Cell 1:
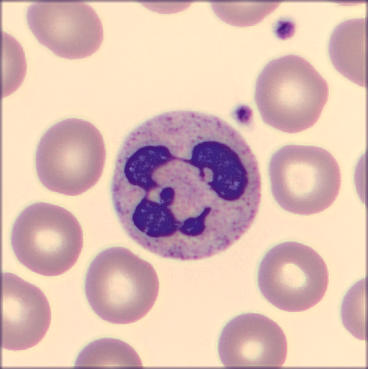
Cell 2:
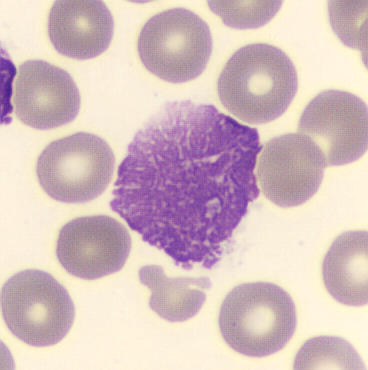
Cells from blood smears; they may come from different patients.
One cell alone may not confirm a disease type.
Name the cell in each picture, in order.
Cell 1: neutrophil
Cell 2: lysed cell